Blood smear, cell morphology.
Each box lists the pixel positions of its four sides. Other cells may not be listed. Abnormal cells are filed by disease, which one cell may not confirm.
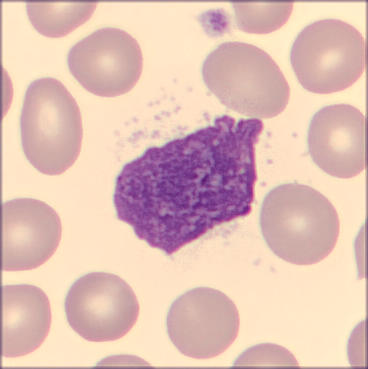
Lysed cell: left=111, top=116, right=261, bottom=257